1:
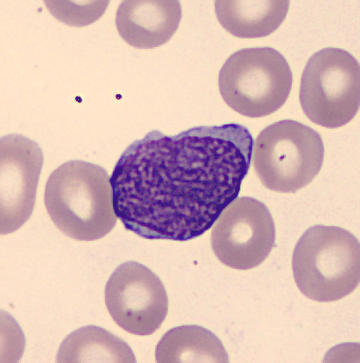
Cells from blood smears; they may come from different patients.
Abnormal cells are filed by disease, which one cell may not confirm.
Lymphoblast.
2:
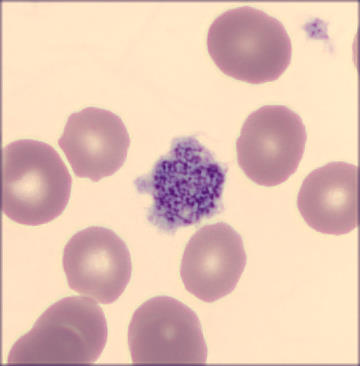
Giant platelet.